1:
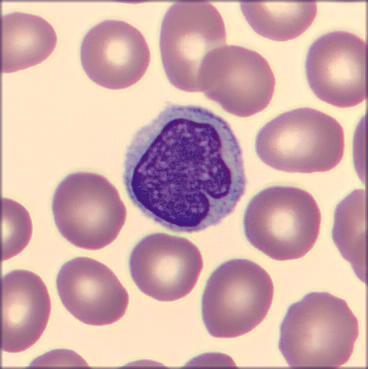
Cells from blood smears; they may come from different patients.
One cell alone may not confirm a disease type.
Lymphocyte.
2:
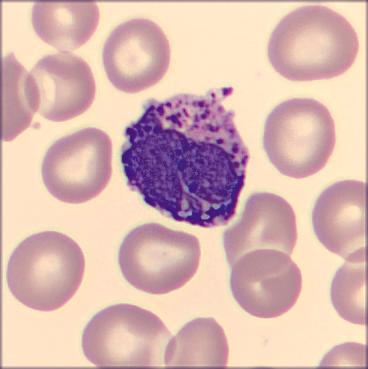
Basophil.
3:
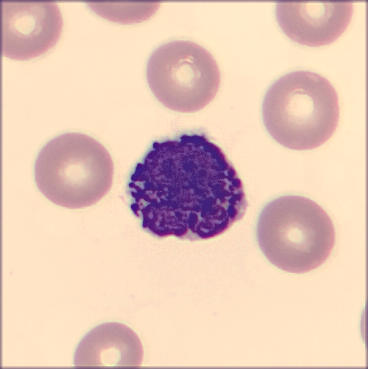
Basophil.
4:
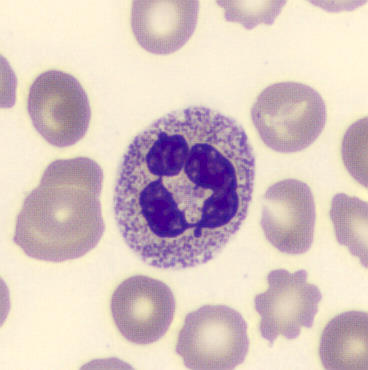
Neutrophil.
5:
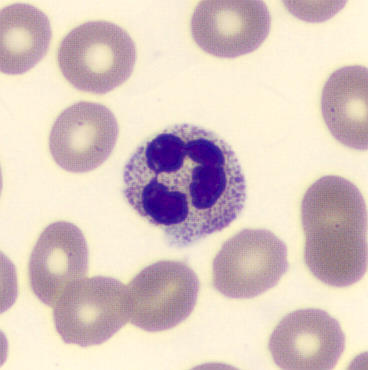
Neutrophil.
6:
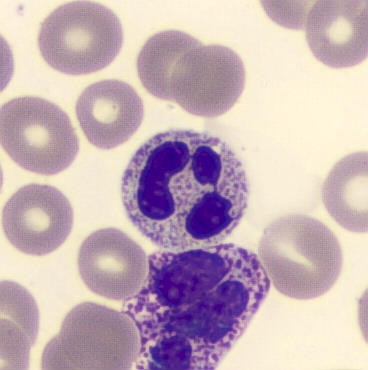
Neutrophil.
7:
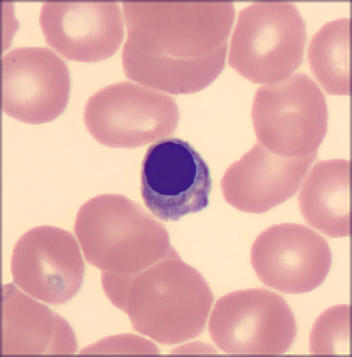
Erythroblast.
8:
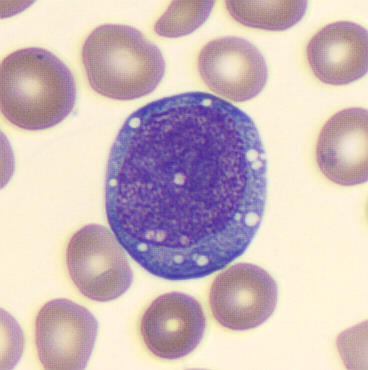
Monoblast.